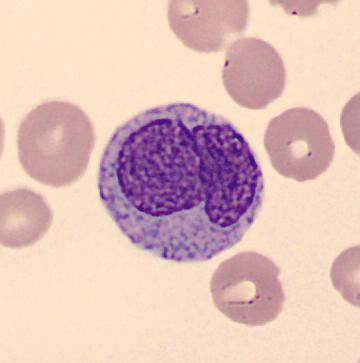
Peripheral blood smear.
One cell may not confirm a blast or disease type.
Monoblast.